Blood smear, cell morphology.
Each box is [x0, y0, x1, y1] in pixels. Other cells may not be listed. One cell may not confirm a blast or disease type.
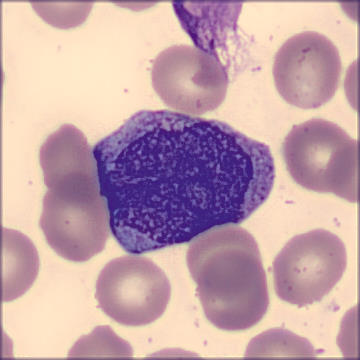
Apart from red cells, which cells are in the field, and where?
Acute promyelocytic leukemia (AML-M3) cell: [93, 104, 277, 254]